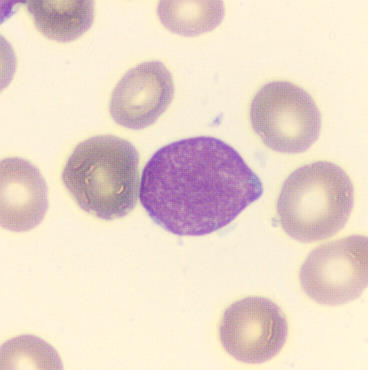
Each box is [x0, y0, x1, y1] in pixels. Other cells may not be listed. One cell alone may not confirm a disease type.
Blood smear, cell morphology.
Lymphoblast: [137, 135, 263, 240]